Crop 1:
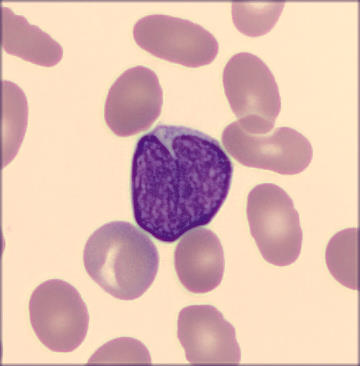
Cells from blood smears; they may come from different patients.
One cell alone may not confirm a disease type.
Lymphoblast.
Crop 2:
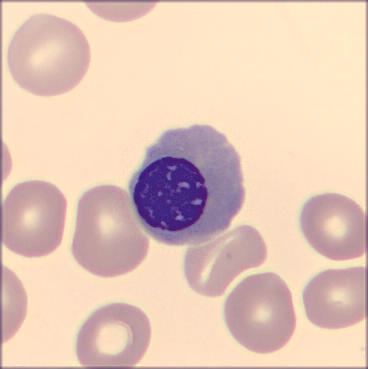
Erythroblast.